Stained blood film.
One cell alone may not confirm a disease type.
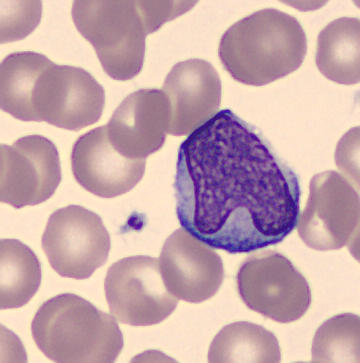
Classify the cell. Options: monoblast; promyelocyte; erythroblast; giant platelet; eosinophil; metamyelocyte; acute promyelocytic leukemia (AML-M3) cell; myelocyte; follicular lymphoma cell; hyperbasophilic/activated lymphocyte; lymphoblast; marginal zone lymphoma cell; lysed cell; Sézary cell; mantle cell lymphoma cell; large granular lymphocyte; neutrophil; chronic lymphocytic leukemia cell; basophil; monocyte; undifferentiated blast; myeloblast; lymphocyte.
The cell is a hyperbasophilic/activated lymphocyte.